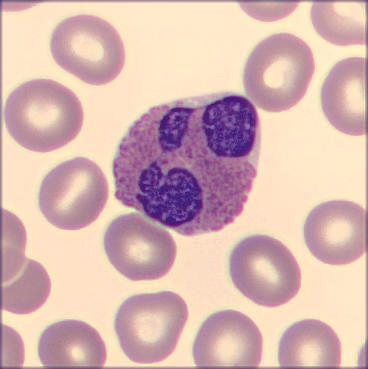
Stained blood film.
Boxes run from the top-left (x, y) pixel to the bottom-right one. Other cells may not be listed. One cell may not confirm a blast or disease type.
Eosinophil: (110, 88) to (262, 237)